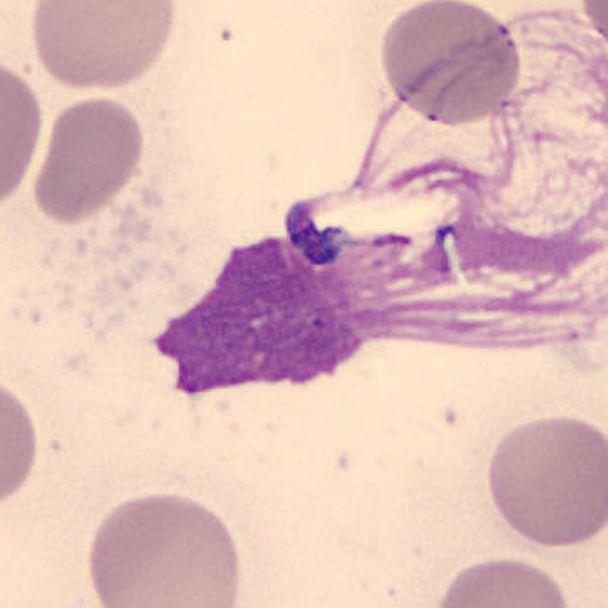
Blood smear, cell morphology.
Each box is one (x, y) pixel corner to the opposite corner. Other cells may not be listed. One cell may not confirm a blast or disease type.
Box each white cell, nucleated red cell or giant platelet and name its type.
Lysed cell: (155, 229) to (365, 397)